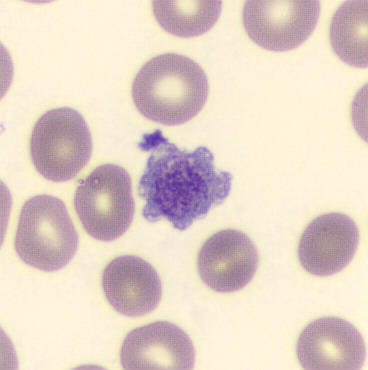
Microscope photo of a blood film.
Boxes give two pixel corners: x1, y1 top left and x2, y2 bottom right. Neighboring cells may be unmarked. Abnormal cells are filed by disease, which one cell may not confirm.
x1=134 y1=127 x2=232 y2=231: giant platelet